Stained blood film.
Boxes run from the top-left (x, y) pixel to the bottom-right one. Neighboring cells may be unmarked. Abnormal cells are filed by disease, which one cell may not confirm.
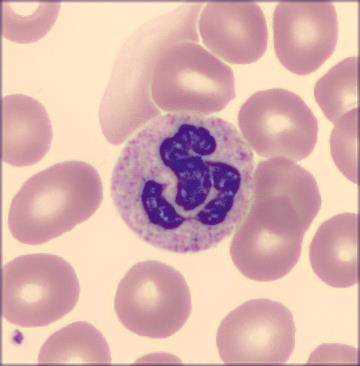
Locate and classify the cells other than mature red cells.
Neutrophil: (110, 112) to (255, 257)